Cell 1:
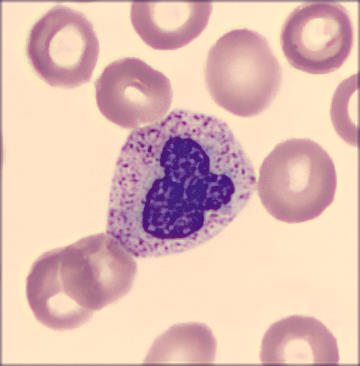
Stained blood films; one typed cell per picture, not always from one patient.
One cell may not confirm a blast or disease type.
Neutrophil.
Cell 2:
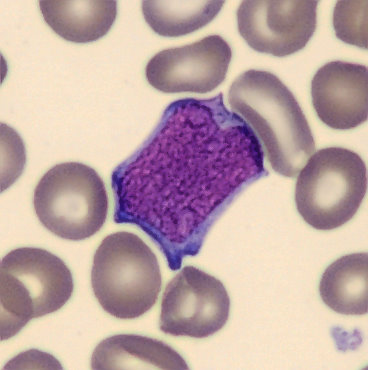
Undifferentiated blast.
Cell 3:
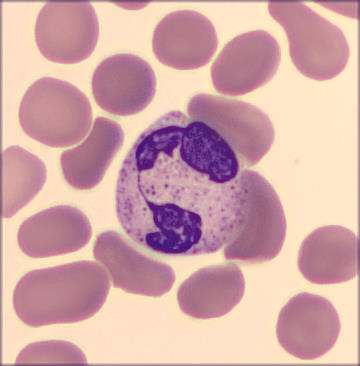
Neutrophil.